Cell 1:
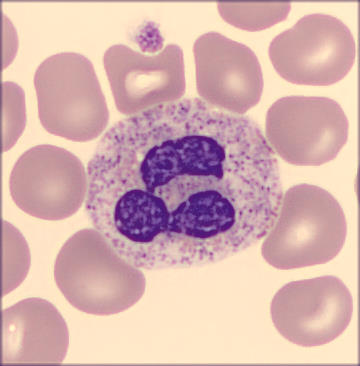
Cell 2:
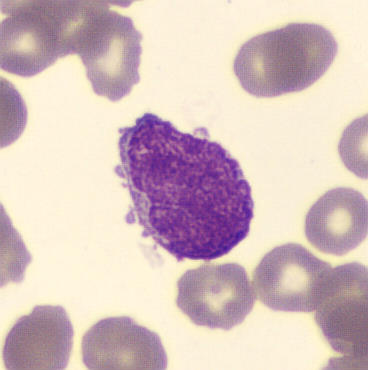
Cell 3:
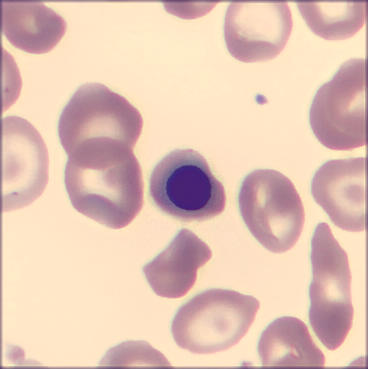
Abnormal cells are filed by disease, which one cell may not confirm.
Separate pictures from peripheral blood smears.
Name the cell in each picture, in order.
Cell 1: neutrophil
Cell 2: acute promyelocytic leukemia (AML-M3) cell
Cell 3: erythroblast